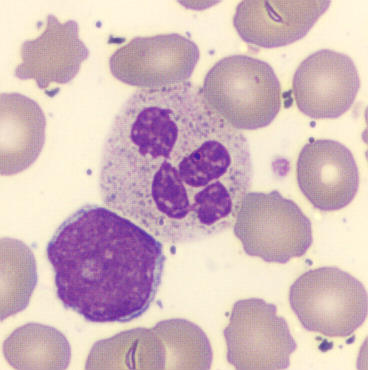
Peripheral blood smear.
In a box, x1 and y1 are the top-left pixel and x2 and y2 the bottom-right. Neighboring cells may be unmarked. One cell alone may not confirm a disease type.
x1=97 y1=79 x2=254 y2=247: neutrophil